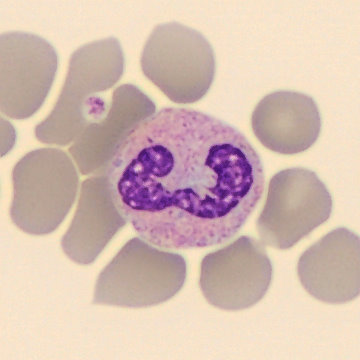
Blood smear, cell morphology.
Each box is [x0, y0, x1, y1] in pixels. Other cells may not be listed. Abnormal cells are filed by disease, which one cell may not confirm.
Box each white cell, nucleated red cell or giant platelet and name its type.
Neutrophil: [110, 103, 268, 252]